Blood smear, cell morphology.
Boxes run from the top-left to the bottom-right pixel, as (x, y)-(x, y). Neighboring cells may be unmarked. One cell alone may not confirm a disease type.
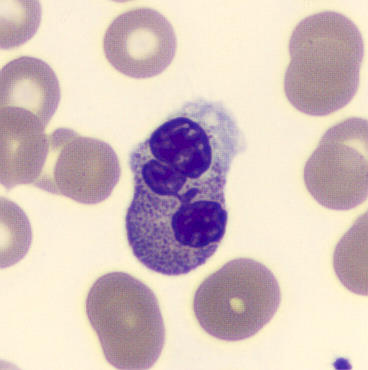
(123, 96)-(243, 281): neutrophil